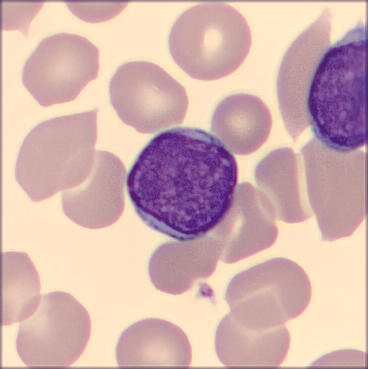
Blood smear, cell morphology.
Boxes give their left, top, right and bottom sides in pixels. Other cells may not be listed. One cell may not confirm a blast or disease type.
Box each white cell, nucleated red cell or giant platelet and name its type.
Chronic lymphocytic leukemia cell: left=126, top=126, right=240, bottom=240
Chronic lymphocytic leukemia cell: left=304, top=19, right=368, bottom=132